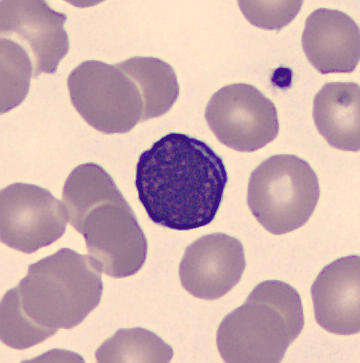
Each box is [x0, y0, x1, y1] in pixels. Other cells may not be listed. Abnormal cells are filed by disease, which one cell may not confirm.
Peripheral blood smear.
Sézary cell: [134, 131, 227, 230]